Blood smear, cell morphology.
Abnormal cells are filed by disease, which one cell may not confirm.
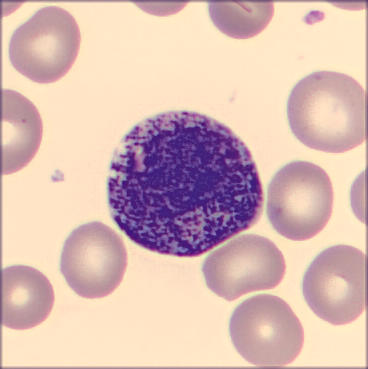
Myelocyte.